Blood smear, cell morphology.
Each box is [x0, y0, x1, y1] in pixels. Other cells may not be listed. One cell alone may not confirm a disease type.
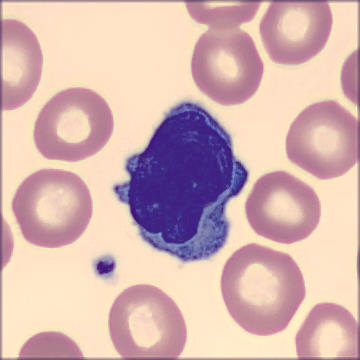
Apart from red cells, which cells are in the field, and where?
Sézary cell: [120, 99, 249, 262]